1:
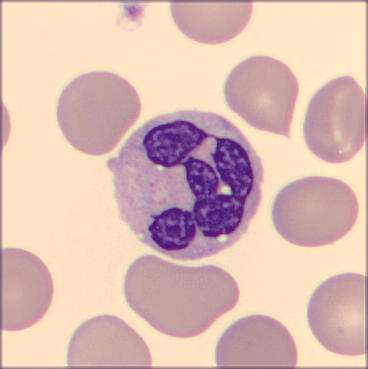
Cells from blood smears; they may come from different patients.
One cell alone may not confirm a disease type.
Neutrophil.
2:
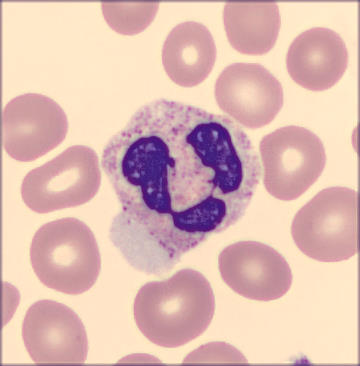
Neutrophil.